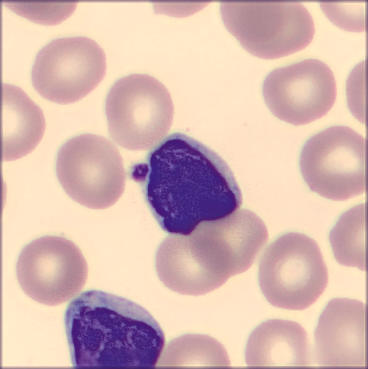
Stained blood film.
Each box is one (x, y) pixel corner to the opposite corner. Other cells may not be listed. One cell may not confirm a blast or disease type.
Chronic lymphocytic leukemia cell: (144, 132) to (241, 236)